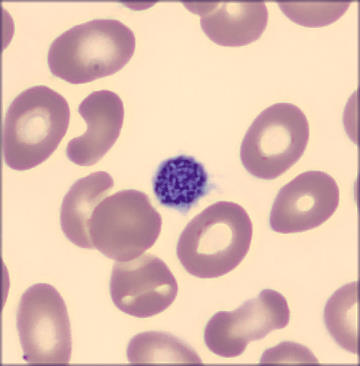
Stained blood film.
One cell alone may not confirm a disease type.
Classified as a giant platelet.